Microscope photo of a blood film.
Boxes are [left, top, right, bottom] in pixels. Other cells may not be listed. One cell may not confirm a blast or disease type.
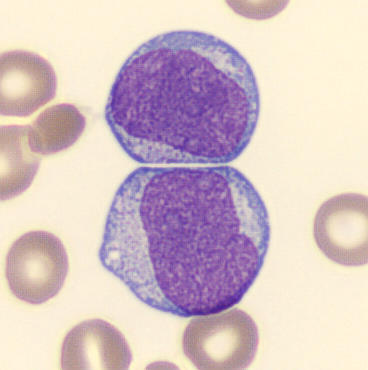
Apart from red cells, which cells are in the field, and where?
Monoblast: [95, 157, 271, 321]
Monoblast: [96, 29, 263, 143]